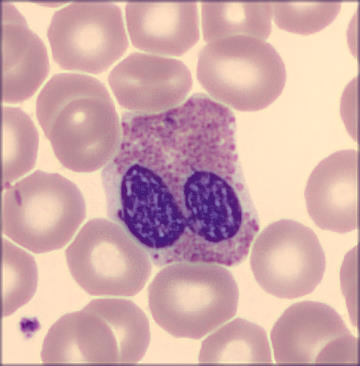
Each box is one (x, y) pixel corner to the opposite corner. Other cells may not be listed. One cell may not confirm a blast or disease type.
Stained blood film.
Eosinophil: (100, 93) to (260, 270)